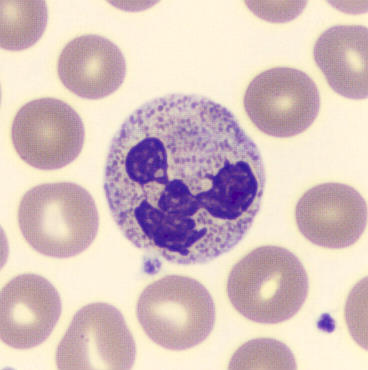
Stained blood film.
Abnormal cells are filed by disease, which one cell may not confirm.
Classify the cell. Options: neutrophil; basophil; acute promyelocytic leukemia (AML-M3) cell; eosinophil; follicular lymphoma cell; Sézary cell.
The cell is a neutrophil.